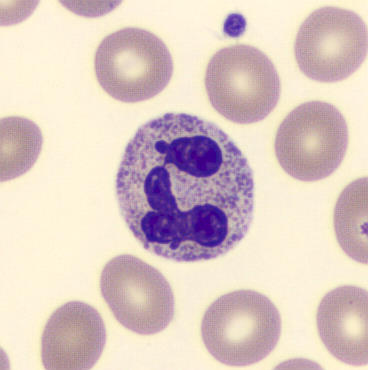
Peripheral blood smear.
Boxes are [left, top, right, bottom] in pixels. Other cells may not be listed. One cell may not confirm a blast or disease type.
Neutrophil: [113, 110, 257, 265]